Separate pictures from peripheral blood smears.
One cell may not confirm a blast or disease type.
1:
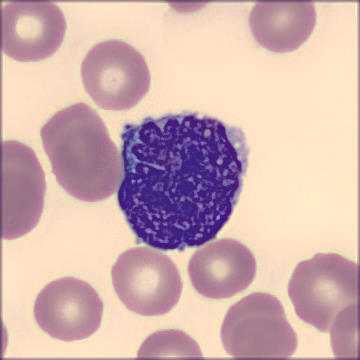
Undifferentiated blast.
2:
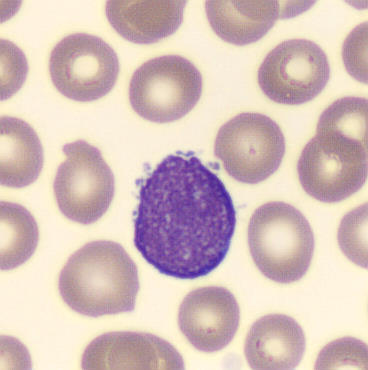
Lymphoblast.
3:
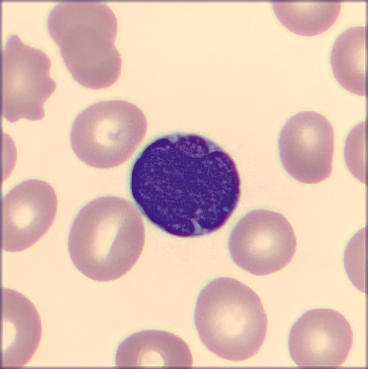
Lymphoblast.
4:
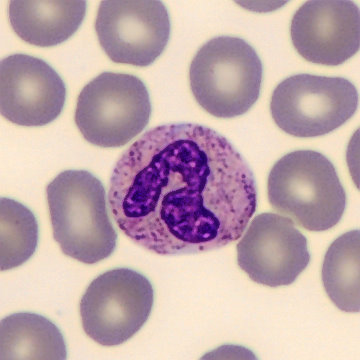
Neutrophil.
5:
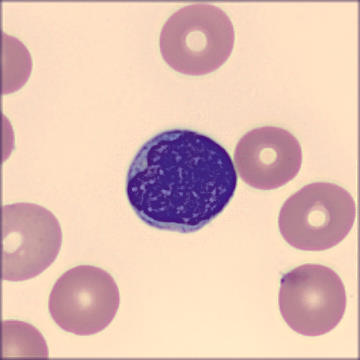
Lymphoblast.
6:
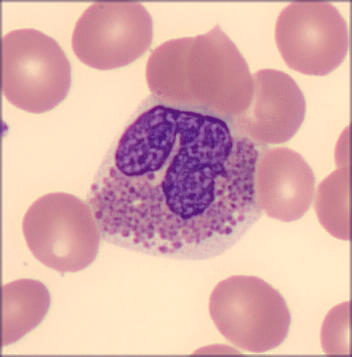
Eosinophil.